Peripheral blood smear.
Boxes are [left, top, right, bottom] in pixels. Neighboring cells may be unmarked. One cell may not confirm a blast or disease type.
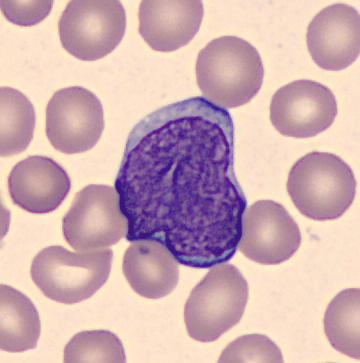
Lymphoblast: [111, 98, 250, 268]